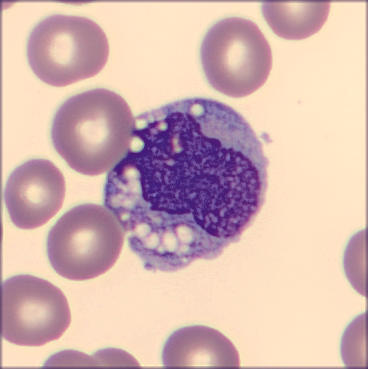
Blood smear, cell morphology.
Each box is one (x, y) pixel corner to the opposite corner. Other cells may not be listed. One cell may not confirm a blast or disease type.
(101, 96) to (269, 274): monocyte